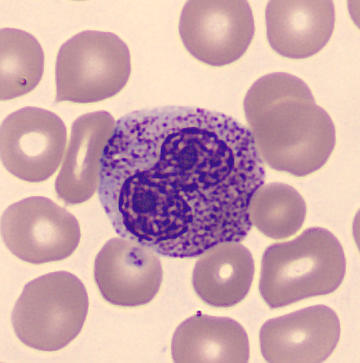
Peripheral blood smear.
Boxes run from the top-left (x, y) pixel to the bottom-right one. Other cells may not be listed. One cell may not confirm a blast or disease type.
Metamyelocyte: (96, 101) to (266, 259)